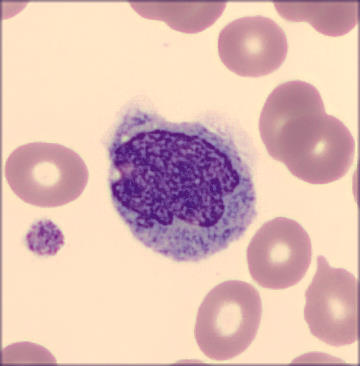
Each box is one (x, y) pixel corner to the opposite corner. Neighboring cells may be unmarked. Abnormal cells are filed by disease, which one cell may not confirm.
Stained blood film.
Monocyte: (105, 106) to (257, 263)